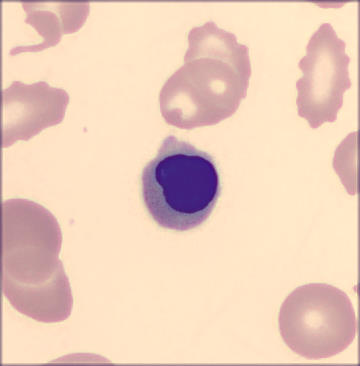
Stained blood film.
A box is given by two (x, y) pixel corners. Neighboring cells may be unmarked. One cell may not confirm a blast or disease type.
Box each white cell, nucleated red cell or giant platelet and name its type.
Erythroblast: (140, 136)-(220, 232)